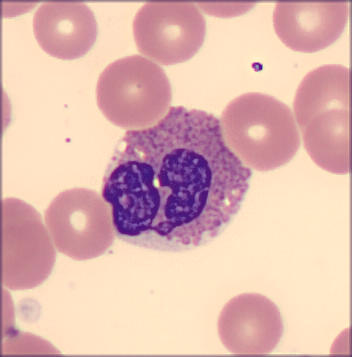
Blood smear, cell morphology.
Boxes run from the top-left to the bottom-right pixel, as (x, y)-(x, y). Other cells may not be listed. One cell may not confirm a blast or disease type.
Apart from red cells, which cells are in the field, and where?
Eosinophil: (101, 106)-(251, 254)